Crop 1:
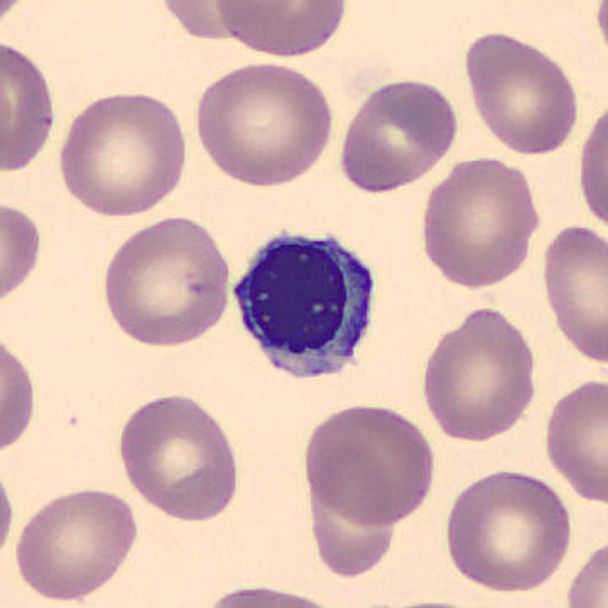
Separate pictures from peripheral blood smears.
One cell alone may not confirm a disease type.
Erythroblast.
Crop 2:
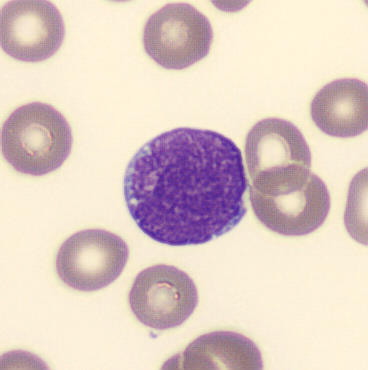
Lymphoblast.
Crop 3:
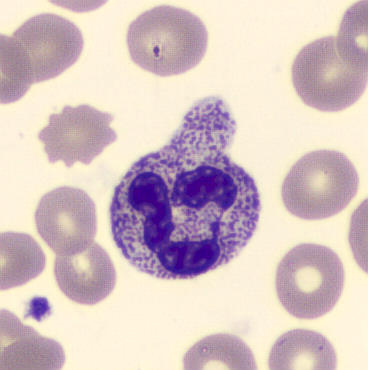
Neutrophil.
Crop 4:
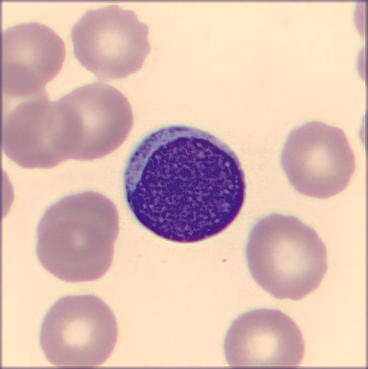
Myeloblast.
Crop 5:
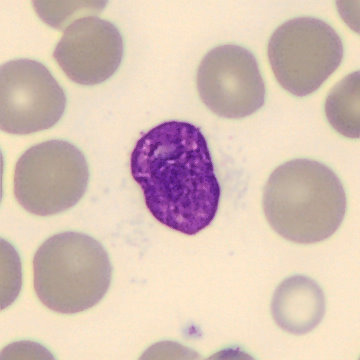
Lysed cell.
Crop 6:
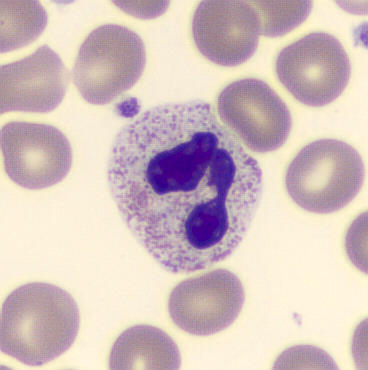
Neutrophil.
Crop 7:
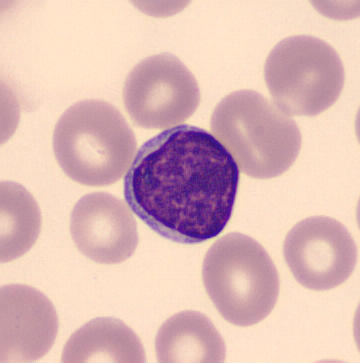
Chronic lymphocytic leukemia cell.
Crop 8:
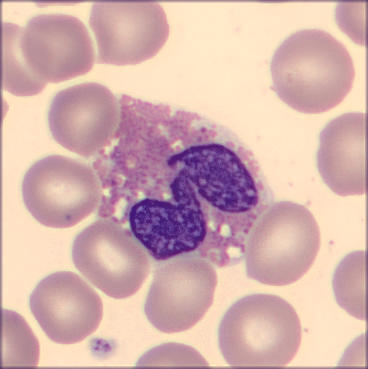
Eosinophil.